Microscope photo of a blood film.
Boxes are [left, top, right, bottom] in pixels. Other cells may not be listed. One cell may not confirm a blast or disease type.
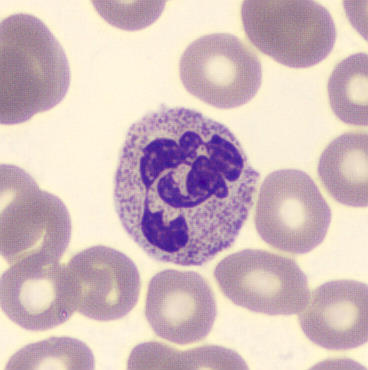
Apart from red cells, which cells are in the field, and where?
Neutrophil: [112, 105, 259, 269]